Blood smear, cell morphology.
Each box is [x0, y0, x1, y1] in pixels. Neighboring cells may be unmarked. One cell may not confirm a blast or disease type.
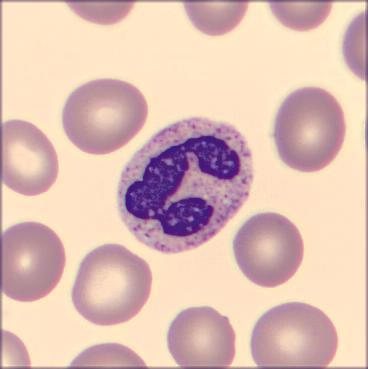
[115, 115, 256, 257]: neutrophil